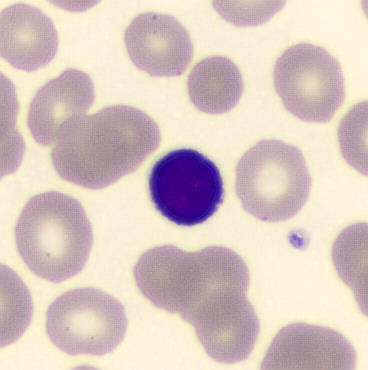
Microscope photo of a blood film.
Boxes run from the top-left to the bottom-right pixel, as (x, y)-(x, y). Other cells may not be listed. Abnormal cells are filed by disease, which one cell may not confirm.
Chronic lymphocytic leukemia cell: (147, 143)-(225, 228)